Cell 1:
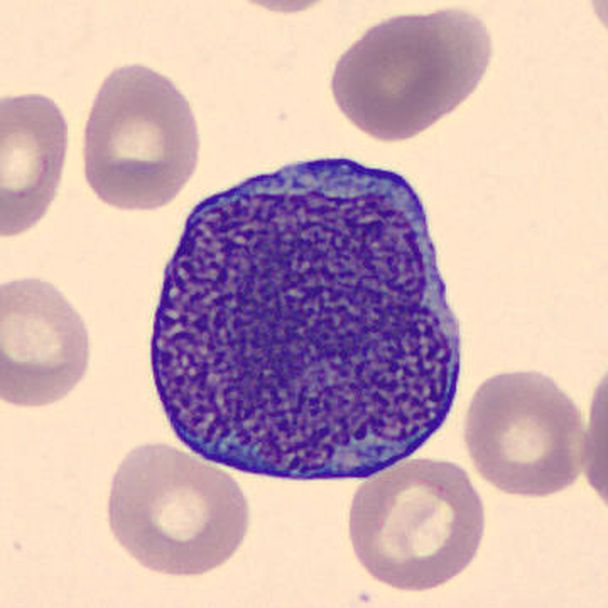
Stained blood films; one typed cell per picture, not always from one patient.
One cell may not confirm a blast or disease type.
Myeloblast.
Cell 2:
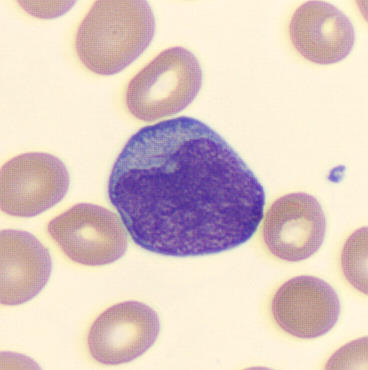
Myeloblast.
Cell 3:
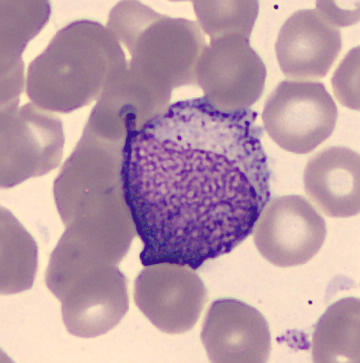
Promyelocyte.